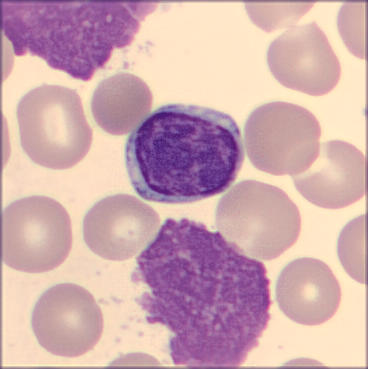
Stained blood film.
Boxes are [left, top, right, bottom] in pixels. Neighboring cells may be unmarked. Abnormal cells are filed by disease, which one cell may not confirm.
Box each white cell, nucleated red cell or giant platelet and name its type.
Lysed cell: [0, 0, 154, 75]
Chronic lymphocytic leukemia cell: [126, 100, 244, 207]
Lysed cell: [129, 213, 289, 369]
3 cells are marked: lysed cell (2) and chronic lymphocytic leukemia cell (1).